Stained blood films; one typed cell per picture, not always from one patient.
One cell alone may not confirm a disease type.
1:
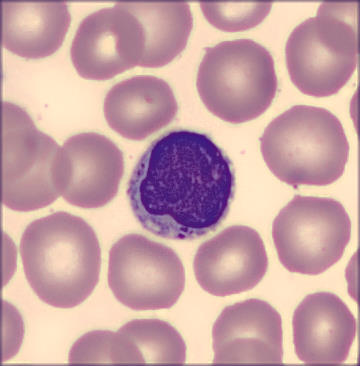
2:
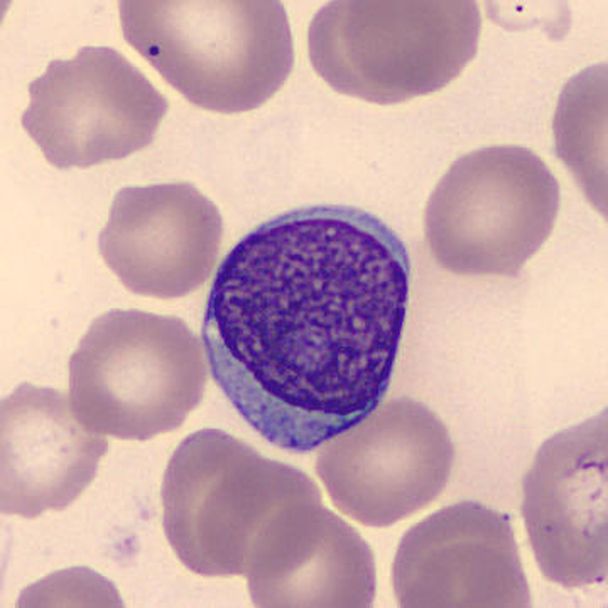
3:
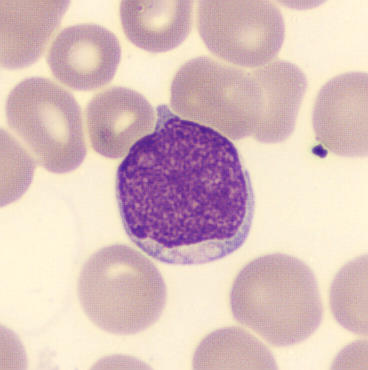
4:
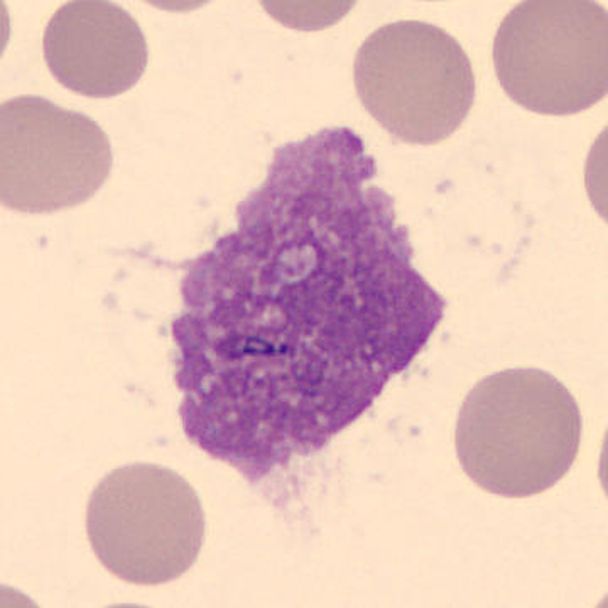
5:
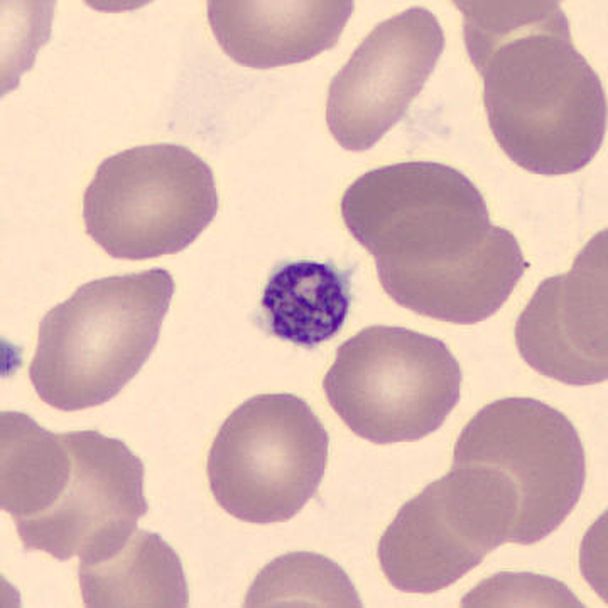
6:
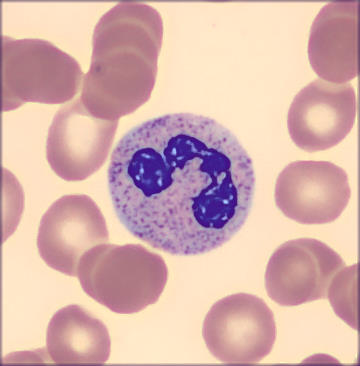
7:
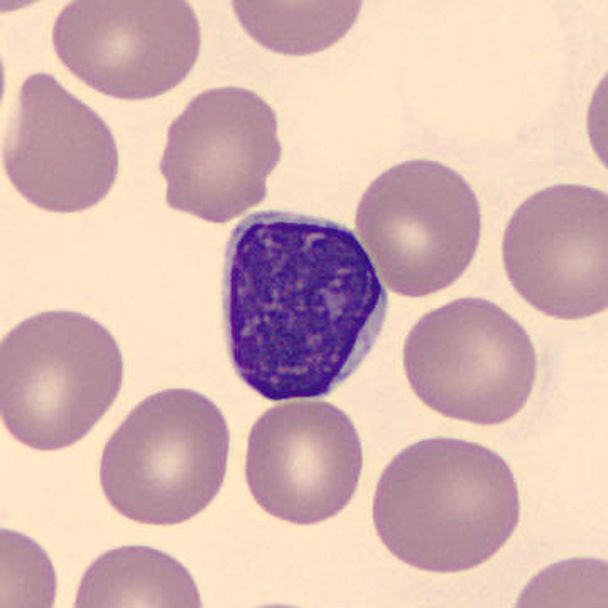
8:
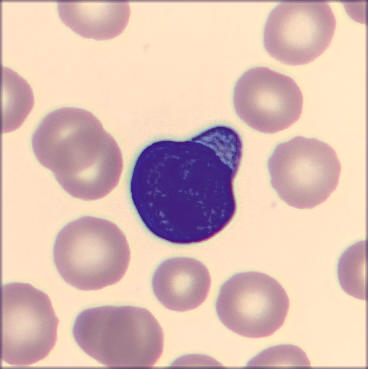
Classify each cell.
1: large granular lymphocyte
2: monoblast
3: monoblast
4: lysed cell
5: giant platelet
6: neutrophil
7: chronic lymphocytic leukemia cell
8: lymphoblast